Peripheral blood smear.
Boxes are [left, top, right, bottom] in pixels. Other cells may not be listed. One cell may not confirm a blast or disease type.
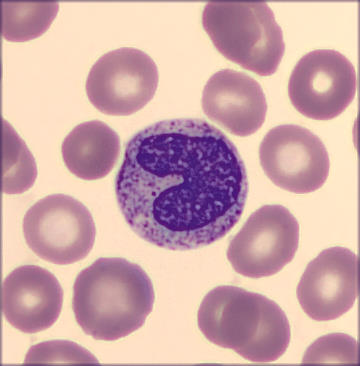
[112, 116, 250, 253]: metamyelocyte